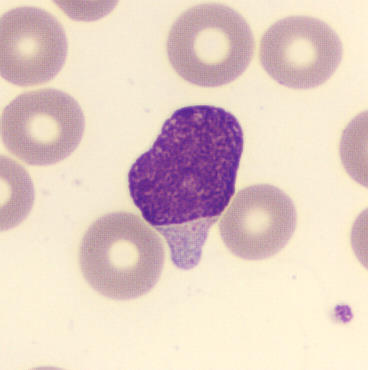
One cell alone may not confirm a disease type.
Peripheral blood smear.
Undifferentiated blast or myeloblast (labeled differently on repeated readings).